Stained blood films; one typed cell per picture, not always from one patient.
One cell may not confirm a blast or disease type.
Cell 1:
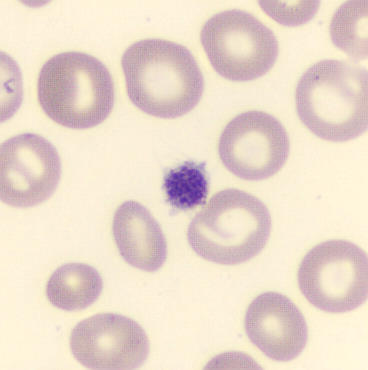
Giant platelet.
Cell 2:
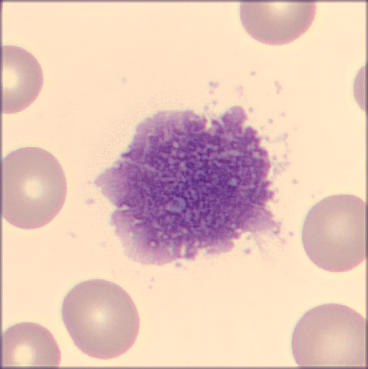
Lysed cell.
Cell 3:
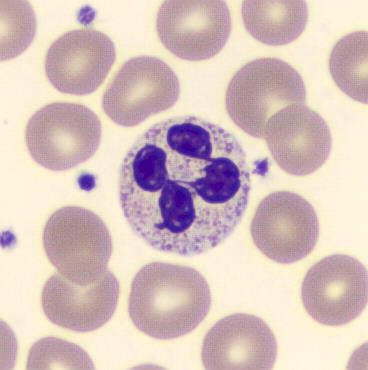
Neutrophil.
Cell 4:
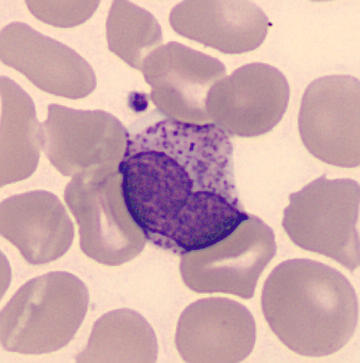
Metamyelocyte.